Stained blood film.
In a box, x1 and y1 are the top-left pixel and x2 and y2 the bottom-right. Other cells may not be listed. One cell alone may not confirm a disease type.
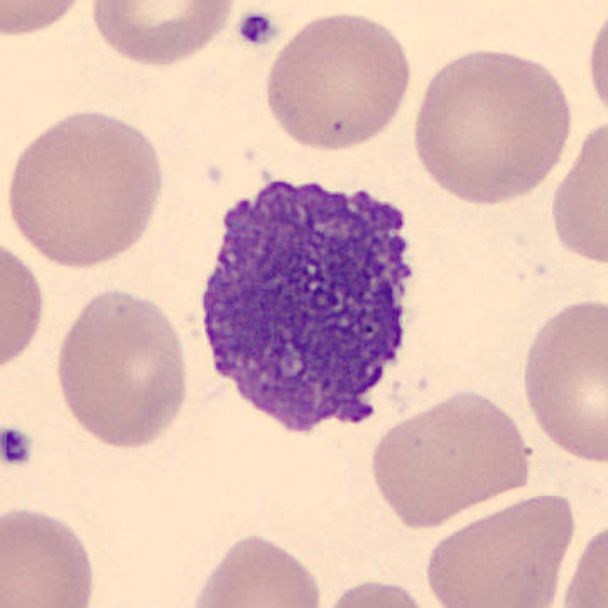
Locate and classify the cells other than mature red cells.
Lysed cell: x1=201 y1=178 x2=416 y2=432